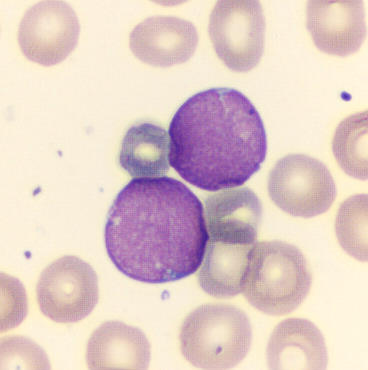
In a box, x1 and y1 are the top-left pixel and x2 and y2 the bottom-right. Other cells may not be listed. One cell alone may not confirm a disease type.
Peripheral blood smear.
x1=102 y1=175 x2=208 y2=285: lymphoblast
x1=166 y1=83 x2=269 y2=191: lymphoblast